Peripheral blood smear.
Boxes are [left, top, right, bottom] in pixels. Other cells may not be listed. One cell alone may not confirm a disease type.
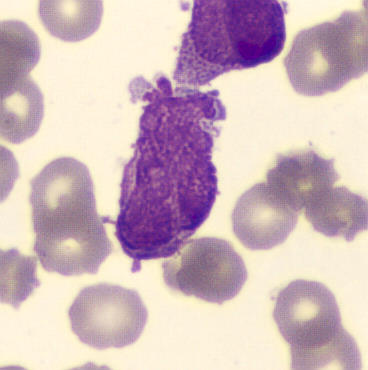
Acute promyelocytic leukemia (AML-M3) cell: [113, 72, 227, 262]